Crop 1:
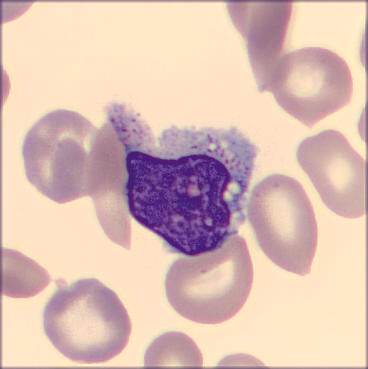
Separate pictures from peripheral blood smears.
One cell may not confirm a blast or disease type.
Large granular lymphocyte.
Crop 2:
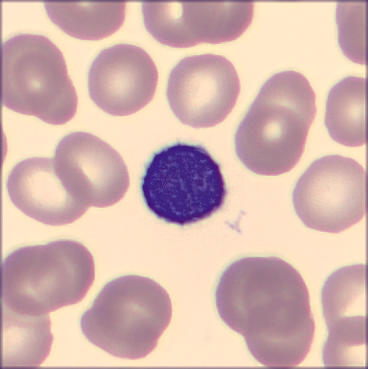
Lymphocyte.